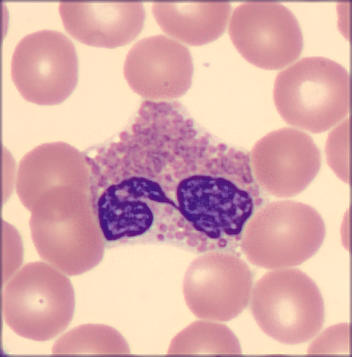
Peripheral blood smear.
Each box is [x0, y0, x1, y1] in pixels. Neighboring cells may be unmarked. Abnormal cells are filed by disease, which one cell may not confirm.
Eosinophil: [85, 97, 260, 256]